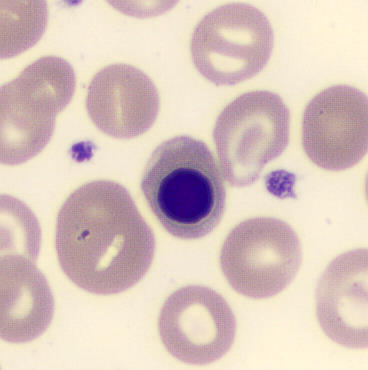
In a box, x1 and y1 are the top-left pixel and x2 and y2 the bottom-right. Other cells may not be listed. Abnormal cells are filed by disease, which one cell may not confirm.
Peripheral blood smear.
Erythroblast: x1=141 y1=135 x2=226 y2=240